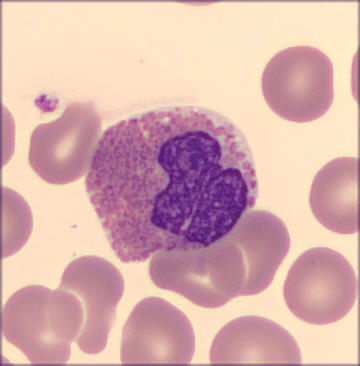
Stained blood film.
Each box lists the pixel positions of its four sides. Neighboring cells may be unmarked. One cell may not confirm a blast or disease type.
Eosinophil: left=86, top=103, right=258, bottom=263